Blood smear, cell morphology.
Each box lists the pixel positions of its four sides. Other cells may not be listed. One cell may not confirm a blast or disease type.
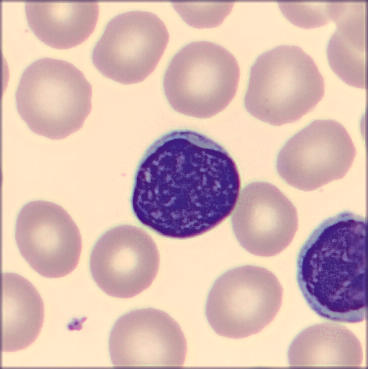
Chronic lymphocytic leukemia cell: left=130, top=126, right=241, bottom=240
Chronic lymphocytic leukemia cell: left=287, top=220, right=368, bottom=319